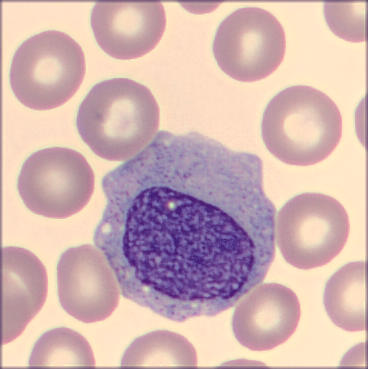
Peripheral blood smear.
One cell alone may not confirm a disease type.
Cell type: monocyte.